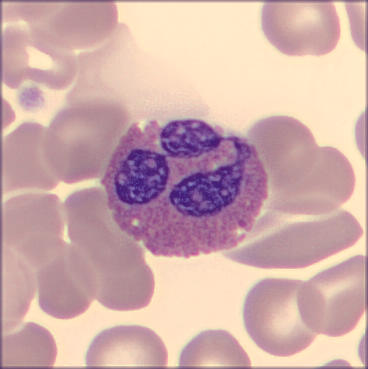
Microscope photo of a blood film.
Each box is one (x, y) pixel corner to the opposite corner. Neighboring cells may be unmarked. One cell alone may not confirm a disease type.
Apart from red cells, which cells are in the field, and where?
Eosinophil: (101, 116) to (267, 260)